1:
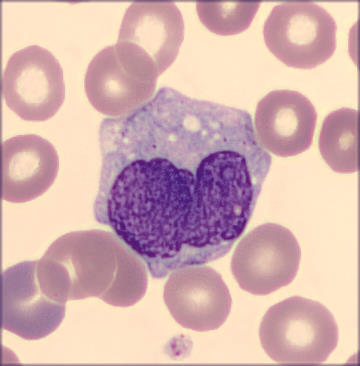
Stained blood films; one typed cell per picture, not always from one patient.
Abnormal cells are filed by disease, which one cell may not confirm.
Monocyte.
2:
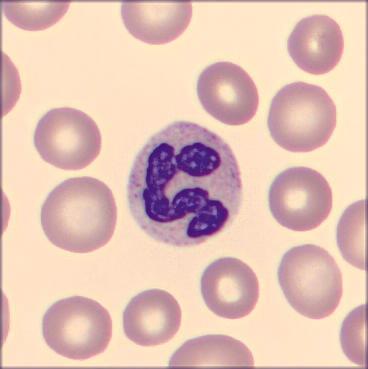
Neutrophil.
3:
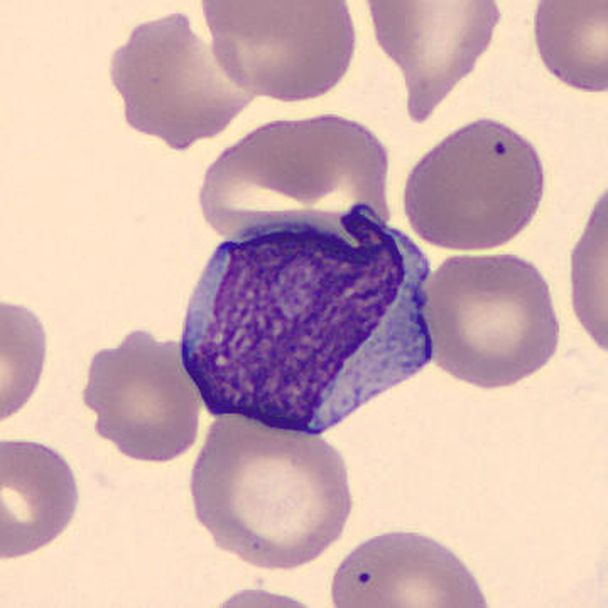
Myeloblast.